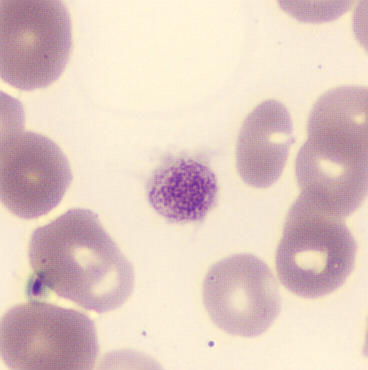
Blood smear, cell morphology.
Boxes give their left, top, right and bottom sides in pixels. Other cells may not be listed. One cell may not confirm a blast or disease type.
Giant platelet: left=144, top=155, right=221, bottom=223